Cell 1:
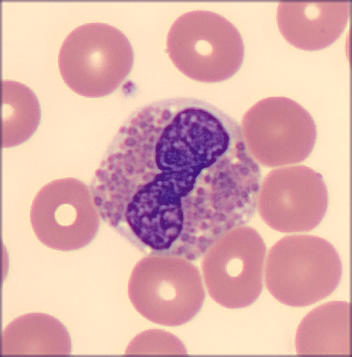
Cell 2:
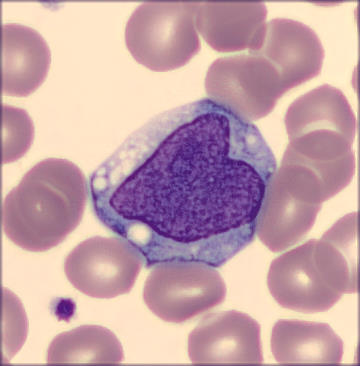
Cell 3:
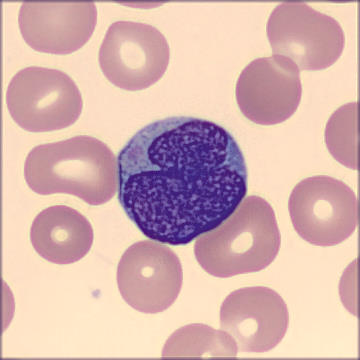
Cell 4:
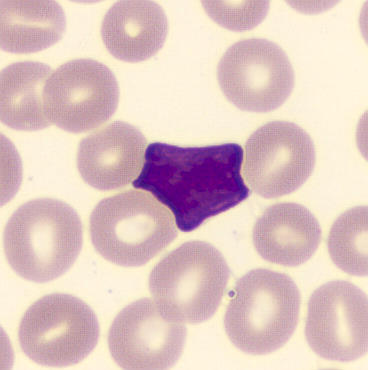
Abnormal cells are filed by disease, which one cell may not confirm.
Stained blood films; one typed cell per picture, not always from one patient.
Cell 1: eosinophil
Cell 2: hyperbasophilic/activated lymphocyte
Cell 3: myeloblast
Cell 4: follicular lymphoma cell